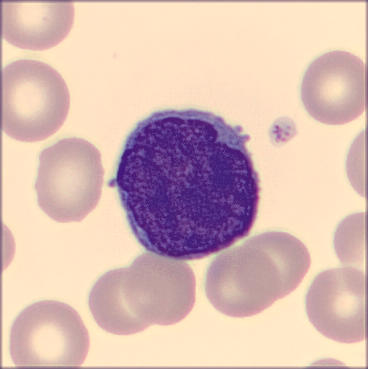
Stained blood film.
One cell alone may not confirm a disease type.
This is a Sézary cell.